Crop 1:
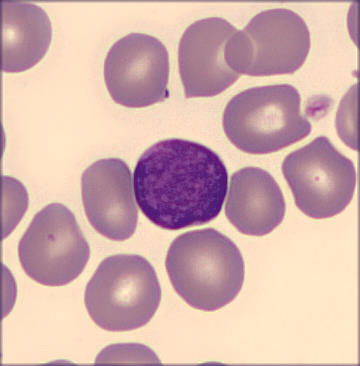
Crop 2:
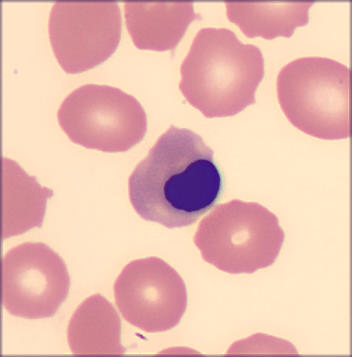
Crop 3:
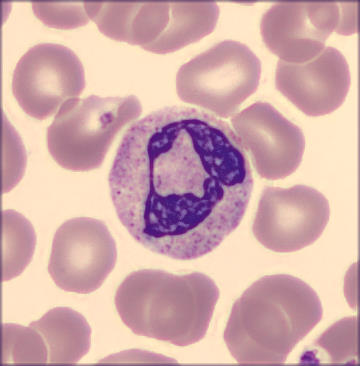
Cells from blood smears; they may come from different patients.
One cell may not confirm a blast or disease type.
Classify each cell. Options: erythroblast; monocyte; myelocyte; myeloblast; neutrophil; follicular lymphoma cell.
Crop 1: follicular lymphoma cell
Crop 2: erythroblast
Crop 3: neutrophil